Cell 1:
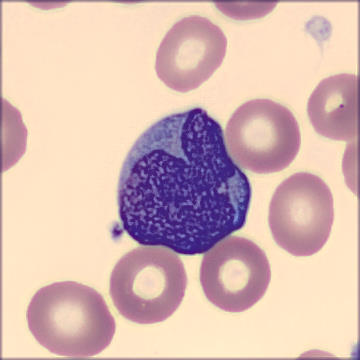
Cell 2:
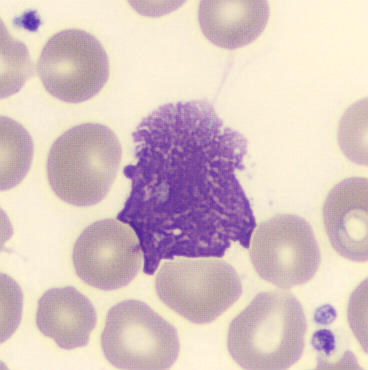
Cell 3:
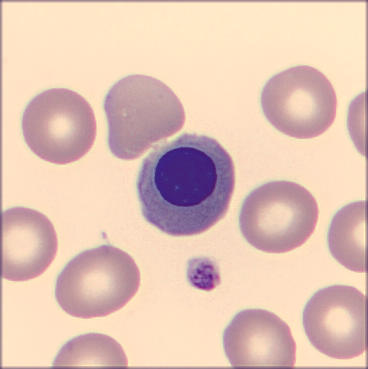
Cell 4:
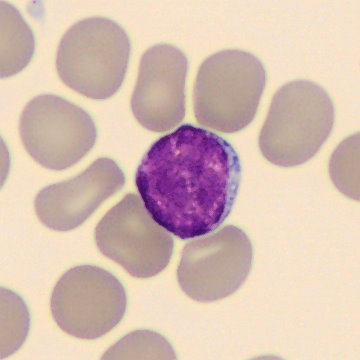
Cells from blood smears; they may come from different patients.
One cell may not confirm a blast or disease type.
Cell 1: myeloblast
Cell 2: lysed cell
Cell 3: erythroblast
Cell 4: chronic lymphocytic leukemia cell